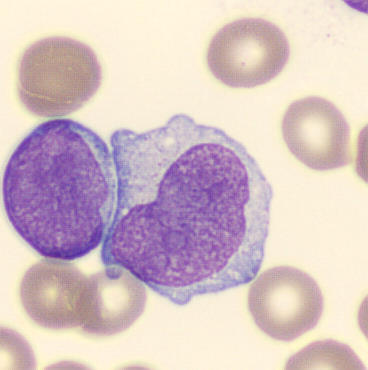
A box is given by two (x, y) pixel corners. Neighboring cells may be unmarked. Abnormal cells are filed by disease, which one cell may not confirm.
Microscope photo of a blood film.
(7, 92)-(109, 261): monoblast
(99, 112)-(274, 305): monoblast
(325, 0)-(368, 15): lysed cell
3 cells are marked: monoblast (2) and lysed cell (1).